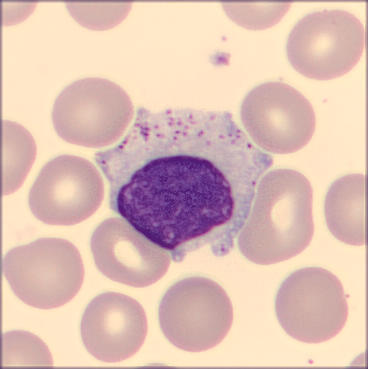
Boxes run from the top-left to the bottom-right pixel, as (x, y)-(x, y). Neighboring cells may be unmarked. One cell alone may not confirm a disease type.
Blood smear, cell morphology.
Large granular lymphocyte: (98, 104)-(260, 261)